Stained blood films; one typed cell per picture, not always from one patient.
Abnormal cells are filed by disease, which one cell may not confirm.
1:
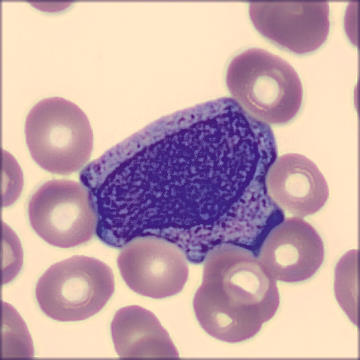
Acute promyelocytic leukemia (AML-M3) cell.
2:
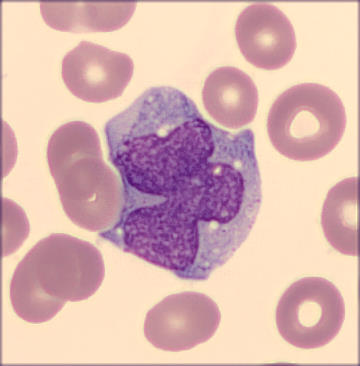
Monocyte.